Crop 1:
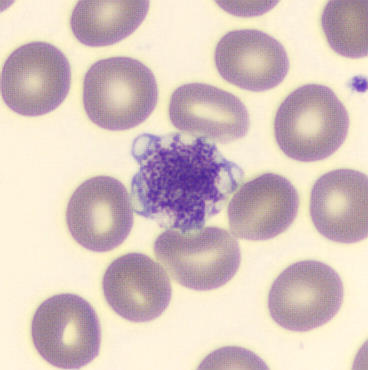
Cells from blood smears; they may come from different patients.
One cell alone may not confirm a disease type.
Giant platelet.
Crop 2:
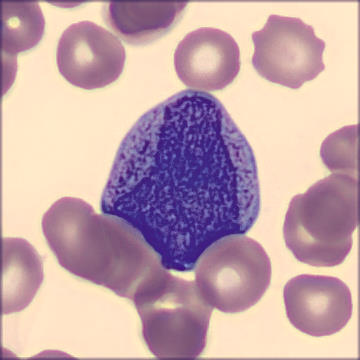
Acute promyelocytic leukemia (AML-M3) cell.
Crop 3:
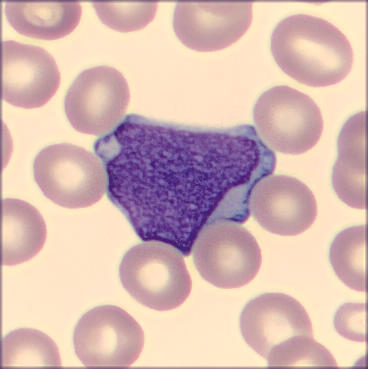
Myeloblast.